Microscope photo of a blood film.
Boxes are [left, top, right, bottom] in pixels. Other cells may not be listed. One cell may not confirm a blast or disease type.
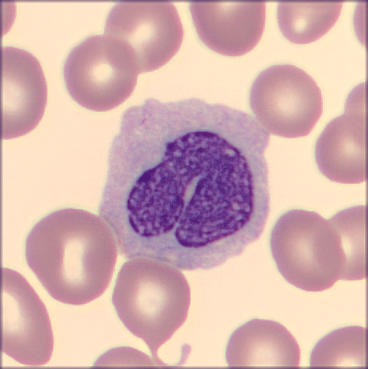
Monocyte: [97, 97, 273, 272]